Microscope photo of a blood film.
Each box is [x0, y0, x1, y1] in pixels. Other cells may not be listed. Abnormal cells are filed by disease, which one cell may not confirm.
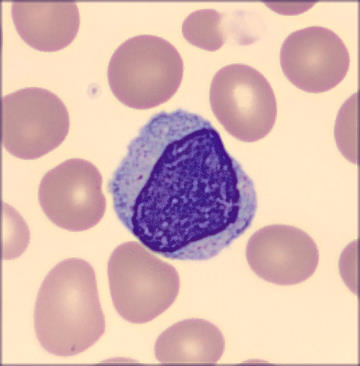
Large granular lymphocyte: [108, 108, 257, 263]